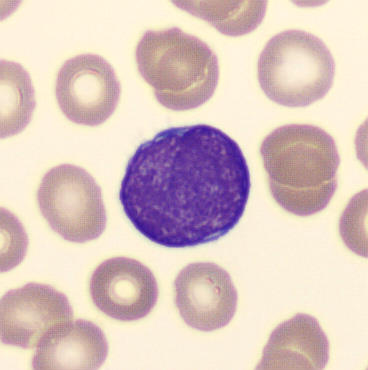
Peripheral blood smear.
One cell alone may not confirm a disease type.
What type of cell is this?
Mantle cell lymphoma cell.